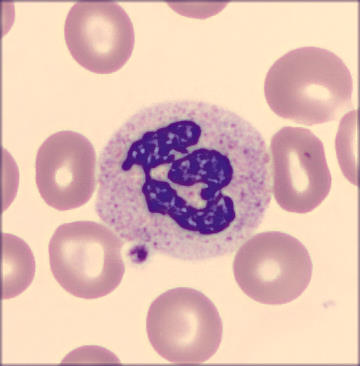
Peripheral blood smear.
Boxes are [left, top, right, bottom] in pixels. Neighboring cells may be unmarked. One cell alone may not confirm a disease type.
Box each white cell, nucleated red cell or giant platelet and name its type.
Neutrophil: [95, 96, 271, 264]